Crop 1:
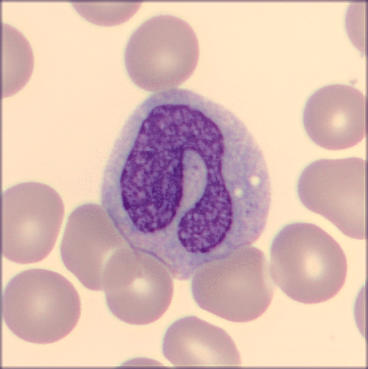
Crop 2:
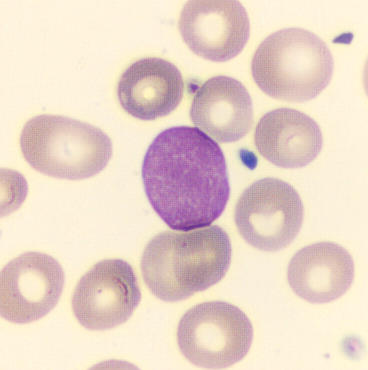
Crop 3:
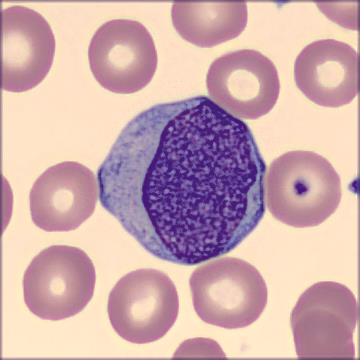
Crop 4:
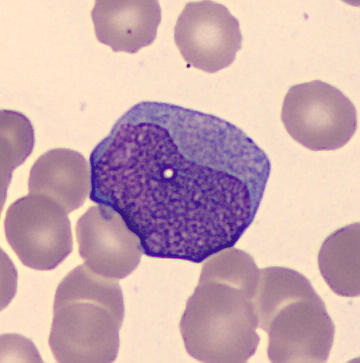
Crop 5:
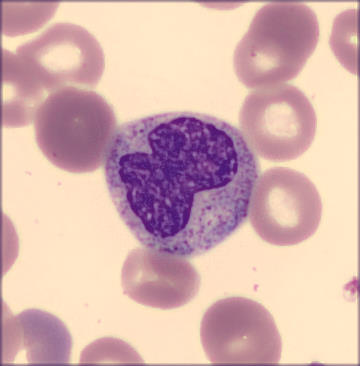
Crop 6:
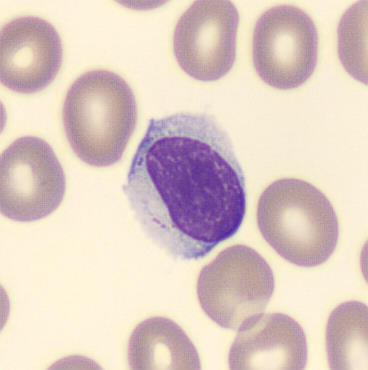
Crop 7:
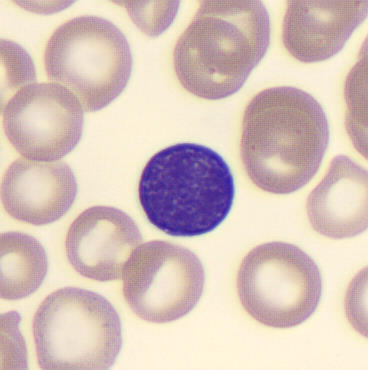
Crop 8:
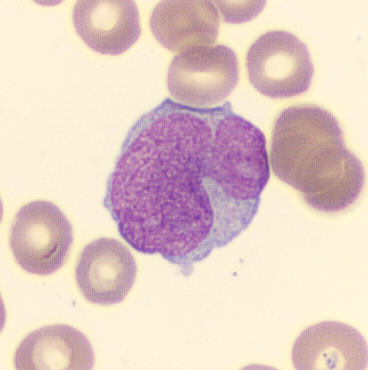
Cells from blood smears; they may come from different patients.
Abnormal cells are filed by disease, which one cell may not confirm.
Crop 1: monocyte
Crop 2: lymphoblast
Crop 3: myeloblast
Crop 4: myeloblast
Crop 5: metamyelocyte
Crop 6: large granular lymphocyte
Crop 7: lymphoblast
Crop 8: acute promyelocytic leukemia (AML-M3) cell